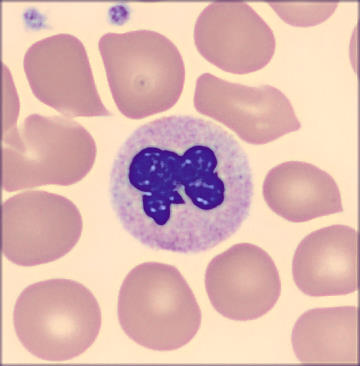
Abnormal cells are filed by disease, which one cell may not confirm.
Peripheral blood smear.
Neutrophil.